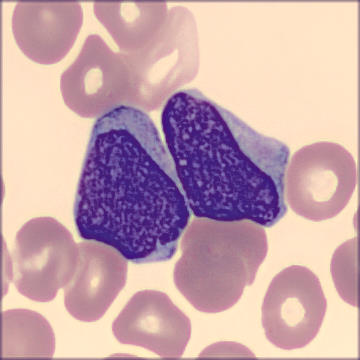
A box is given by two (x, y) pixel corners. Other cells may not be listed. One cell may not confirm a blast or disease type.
Peripheral blood smear.
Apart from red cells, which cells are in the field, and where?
Undifferentiated blast: (73, 105)-(189, 264)
Undifferentiated blast: (161, 87)-(289, 226)